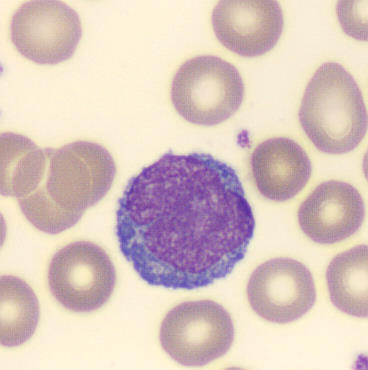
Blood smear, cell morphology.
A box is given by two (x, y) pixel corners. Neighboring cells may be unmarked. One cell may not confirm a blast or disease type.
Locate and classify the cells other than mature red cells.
Hyperbasophilic/activated lymphocyte: (111, 145)-(258, 293)